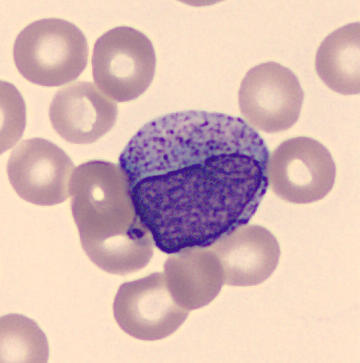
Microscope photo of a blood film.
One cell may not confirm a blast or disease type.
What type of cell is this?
The cell is a large granular lymphocyte.